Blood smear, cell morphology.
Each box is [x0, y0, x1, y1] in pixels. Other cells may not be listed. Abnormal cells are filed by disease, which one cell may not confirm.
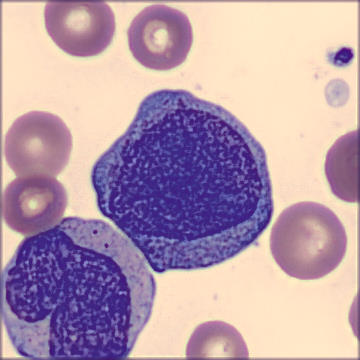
Monocyte: [6, 216, 132, 360]
Acute promyelocytic leukemia (AML-M3) cell: [89, 86, 276, 273]